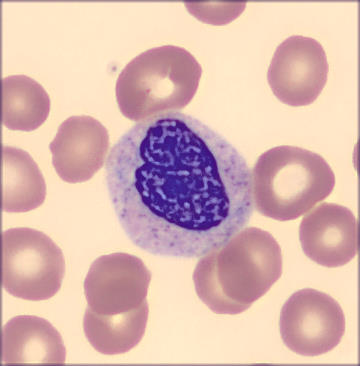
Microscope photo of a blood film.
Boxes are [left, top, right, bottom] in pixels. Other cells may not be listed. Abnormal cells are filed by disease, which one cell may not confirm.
Metamyelocyte: [101, 111, 251, 260]